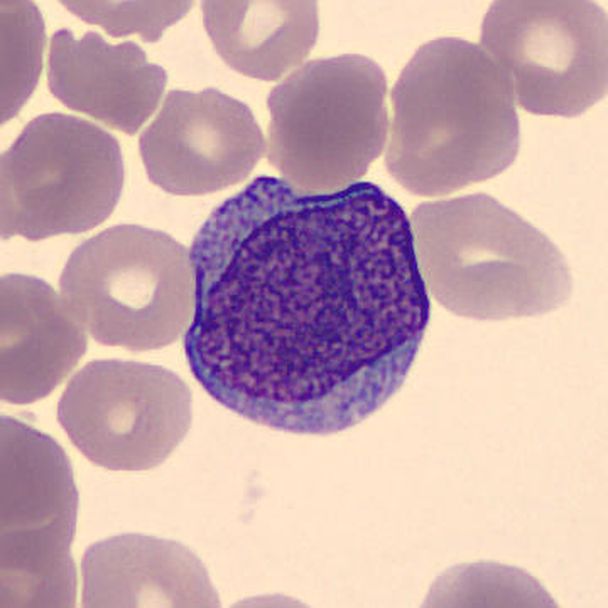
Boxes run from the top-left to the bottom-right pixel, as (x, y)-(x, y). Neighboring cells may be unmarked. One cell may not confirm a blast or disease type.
Stained blood film.
Myeloblast: (182, 172)-(433, 437)